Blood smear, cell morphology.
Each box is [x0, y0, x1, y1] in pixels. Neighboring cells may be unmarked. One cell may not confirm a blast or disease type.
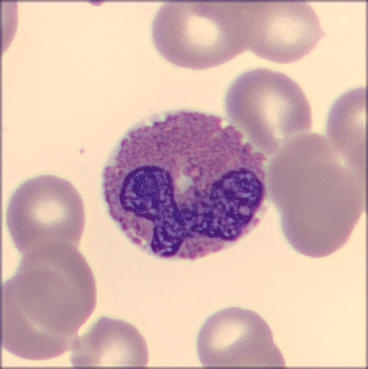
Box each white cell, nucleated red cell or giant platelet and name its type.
Eosinophil: [101, 104, 266, 260]